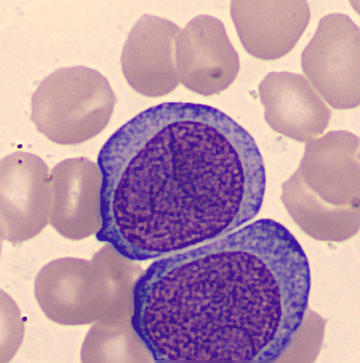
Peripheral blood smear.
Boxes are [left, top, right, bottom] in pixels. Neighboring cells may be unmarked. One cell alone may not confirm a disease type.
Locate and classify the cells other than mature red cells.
Monoblast: [92, 97, 264, 261]
Monoblast: [130, 220, 317, 363]